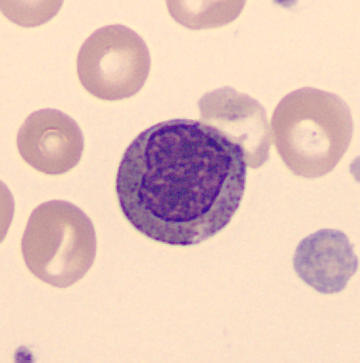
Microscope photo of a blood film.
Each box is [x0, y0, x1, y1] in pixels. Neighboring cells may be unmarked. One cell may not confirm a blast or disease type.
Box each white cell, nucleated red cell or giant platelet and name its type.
Myelocyte: [113, 113, 251, 250]